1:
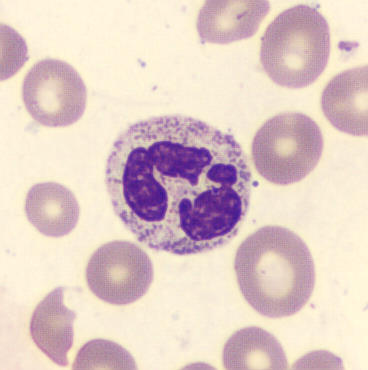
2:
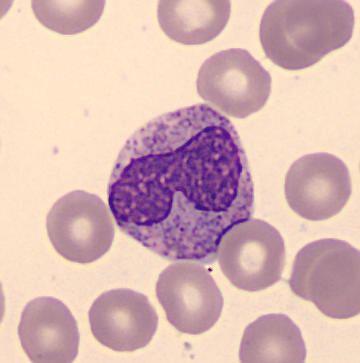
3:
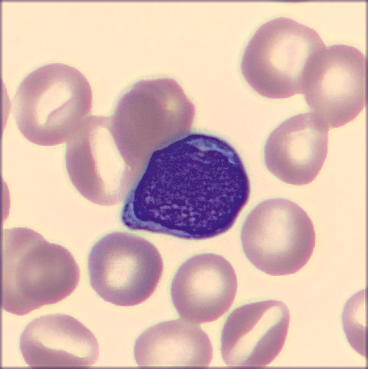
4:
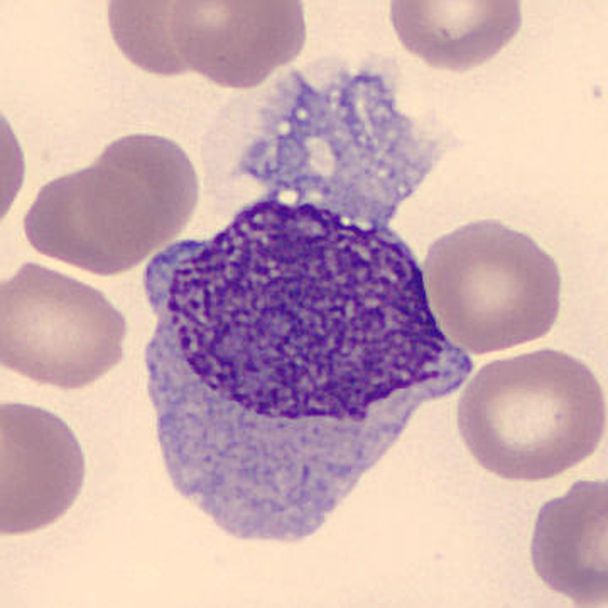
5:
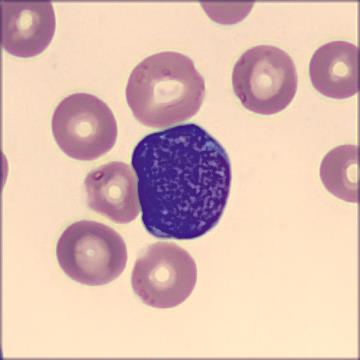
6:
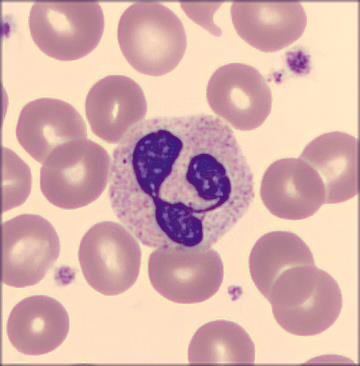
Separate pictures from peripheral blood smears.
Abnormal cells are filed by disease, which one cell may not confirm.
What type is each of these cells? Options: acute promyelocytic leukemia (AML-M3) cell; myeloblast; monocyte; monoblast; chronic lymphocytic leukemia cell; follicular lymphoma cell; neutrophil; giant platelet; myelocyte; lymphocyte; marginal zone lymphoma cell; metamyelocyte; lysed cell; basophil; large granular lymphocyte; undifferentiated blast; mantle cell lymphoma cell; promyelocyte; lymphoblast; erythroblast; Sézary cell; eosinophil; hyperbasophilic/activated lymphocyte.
1: neutrophil
2: metamyelocyte
3: lymphoblast
4: monoblast
5: lymphoblast
6: neutrophil